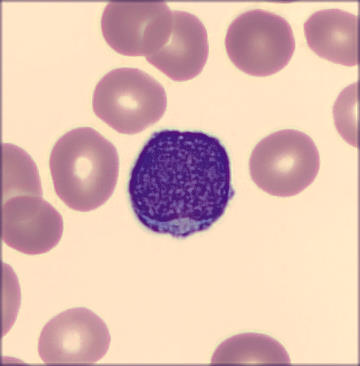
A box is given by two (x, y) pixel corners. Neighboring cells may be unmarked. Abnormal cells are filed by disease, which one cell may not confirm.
Microscope photo of a blood film.
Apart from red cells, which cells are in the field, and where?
Lymphoblast: (126, 126)-(235, 238)